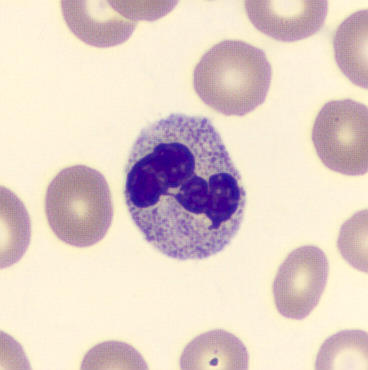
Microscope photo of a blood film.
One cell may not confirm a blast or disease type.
The cell is a neutrophil.